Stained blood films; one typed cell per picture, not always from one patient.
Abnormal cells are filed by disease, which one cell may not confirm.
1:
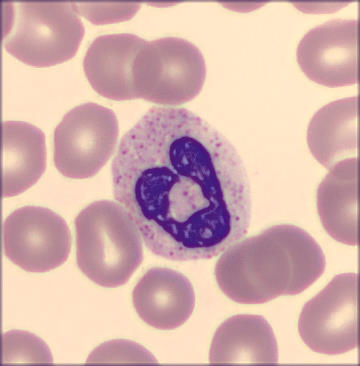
Neutrophil.
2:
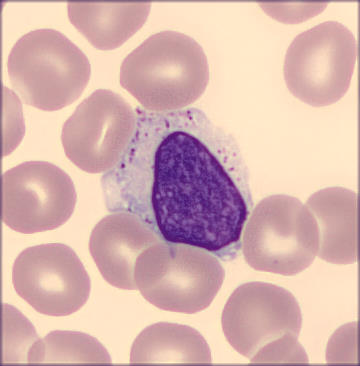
Large granular lymphocyte.